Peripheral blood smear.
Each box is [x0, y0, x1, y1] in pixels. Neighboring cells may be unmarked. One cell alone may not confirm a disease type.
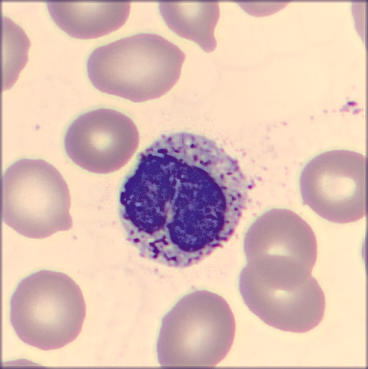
Basophil: [115, 127, 247, 269]